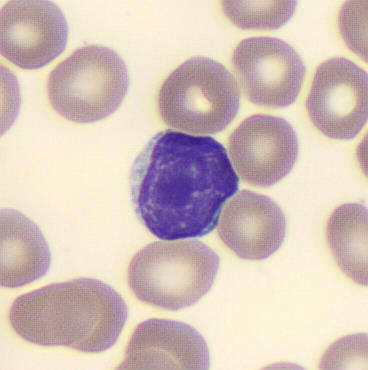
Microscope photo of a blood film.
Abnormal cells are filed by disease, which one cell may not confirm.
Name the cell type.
This is a chronic lymphocytic leukemia cell.